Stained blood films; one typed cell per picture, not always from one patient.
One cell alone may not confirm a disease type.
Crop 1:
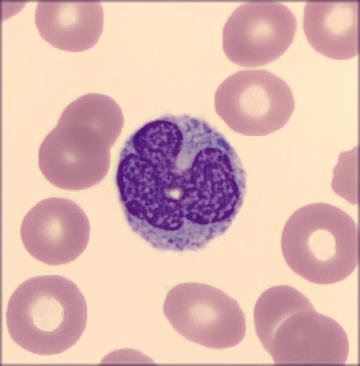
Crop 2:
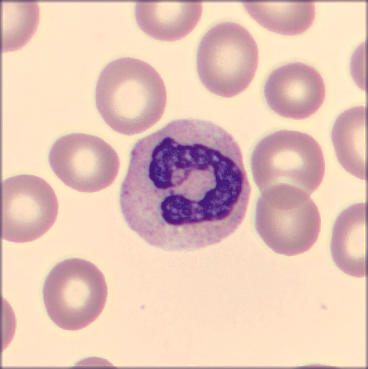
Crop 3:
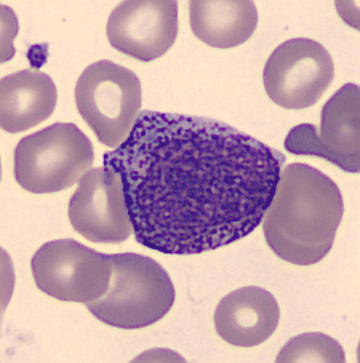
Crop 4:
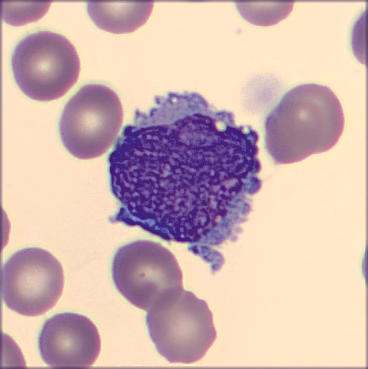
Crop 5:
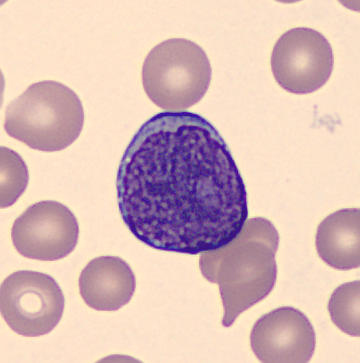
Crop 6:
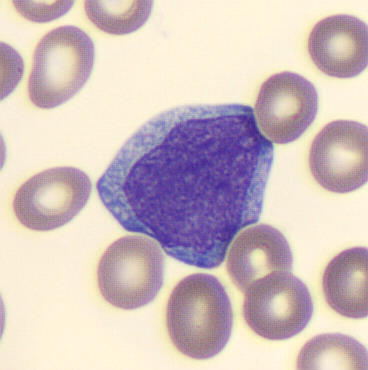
Crop 1: monocyte
Crop 2: neutrophil
Crop 3: promyelocyte
Crop 4: lymphoblast
Crop 5: lymphoblast
Crop 6: myeloblast